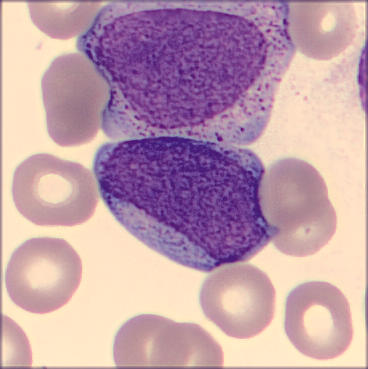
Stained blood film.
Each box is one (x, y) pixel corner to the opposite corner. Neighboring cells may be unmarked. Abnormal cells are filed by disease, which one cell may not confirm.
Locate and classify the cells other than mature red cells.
3 cells are marked: myeloblast (3).
Myeloblast: (76, 2) to (298, 152)
Myeloblast: (90, 133) to (271, 274)
Myeloblast: (354, 11) to (367, 146)